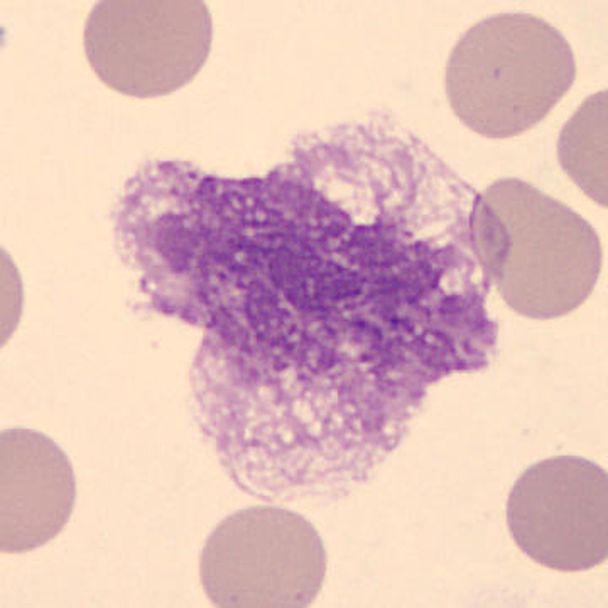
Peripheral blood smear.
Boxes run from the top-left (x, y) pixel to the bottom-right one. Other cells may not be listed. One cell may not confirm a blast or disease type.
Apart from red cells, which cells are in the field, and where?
Lysed cell: (118, 104) to (502, 512)